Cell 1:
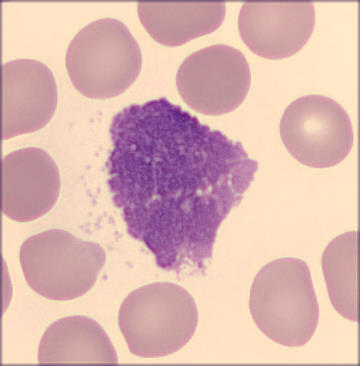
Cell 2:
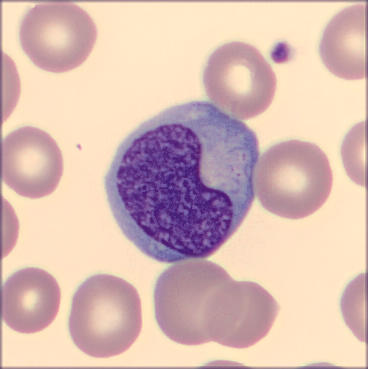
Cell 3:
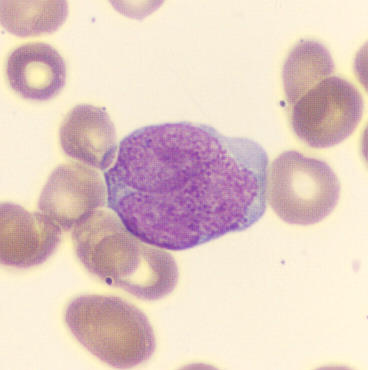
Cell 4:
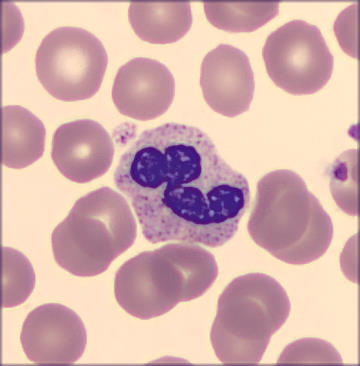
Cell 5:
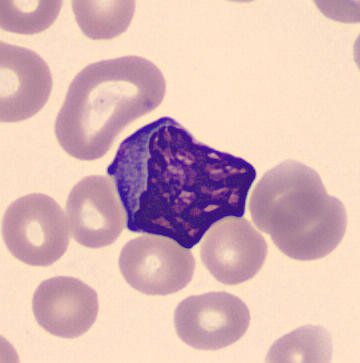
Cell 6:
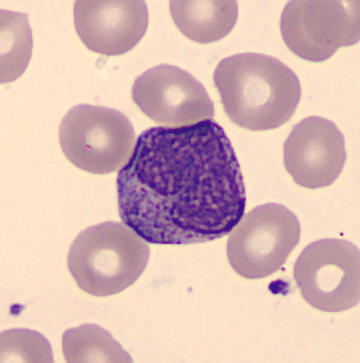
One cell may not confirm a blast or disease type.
Stained blood films; one typed cell per picture, not always from one patient.
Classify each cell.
Cell 1: lysed cell
Cell 2: hyperbasophilic/activated lymphocyte
Cell 3: acute promyelocytic leukemia (AML-M3) cell
Cell 4: neutrophil
Cell 5: lymphocyte
Cell 6: metamyelocyte